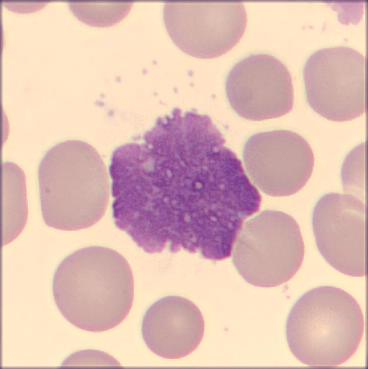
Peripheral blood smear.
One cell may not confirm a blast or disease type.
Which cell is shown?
Lysed cell.